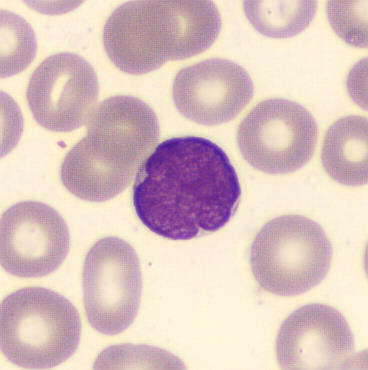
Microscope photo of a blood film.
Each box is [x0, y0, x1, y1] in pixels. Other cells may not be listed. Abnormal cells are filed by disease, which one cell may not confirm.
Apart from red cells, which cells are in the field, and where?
Mantle cell lymphoma cell: [130, 134, 243, 242]